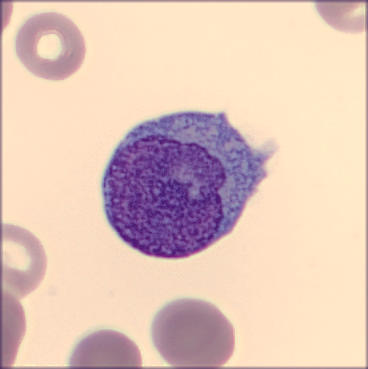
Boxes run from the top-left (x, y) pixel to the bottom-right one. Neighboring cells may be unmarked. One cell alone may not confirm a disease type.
Stained blood film.
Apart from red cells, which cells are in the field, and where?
Myeloblast: (99, 107) to (266, 259)